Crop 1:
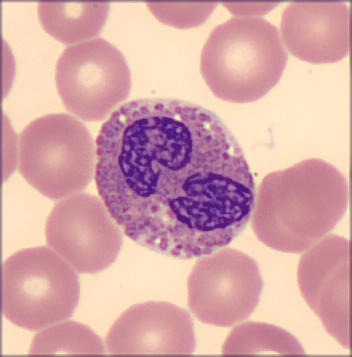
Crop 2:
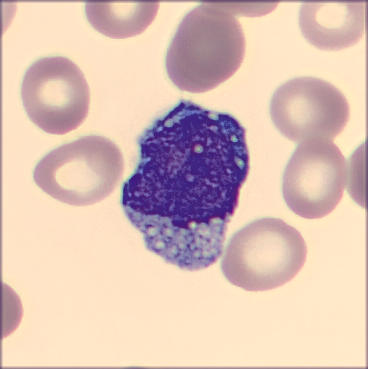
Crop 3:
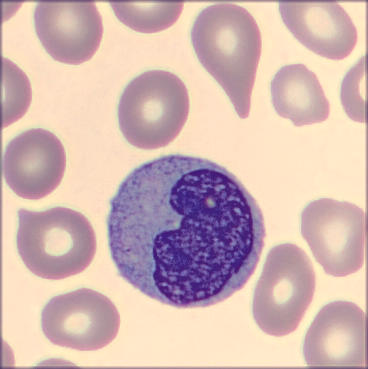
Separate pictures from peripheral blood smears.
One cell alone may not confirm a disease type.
Crop 1: eosinophil
Crop 2: acute promyelocytic leukemia (AML-M3) cell
Crop 3: monocyte